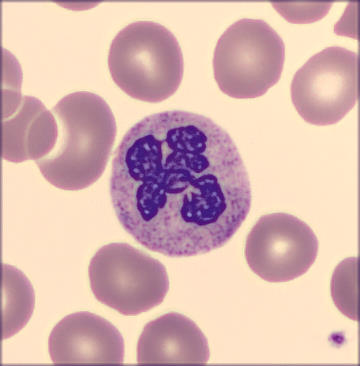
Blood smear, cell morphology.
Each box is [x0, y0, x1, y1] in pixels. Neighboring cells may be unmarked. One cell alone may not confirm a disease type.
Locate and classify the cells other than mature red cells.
Neutrophil: [108, 106, 251, 256]